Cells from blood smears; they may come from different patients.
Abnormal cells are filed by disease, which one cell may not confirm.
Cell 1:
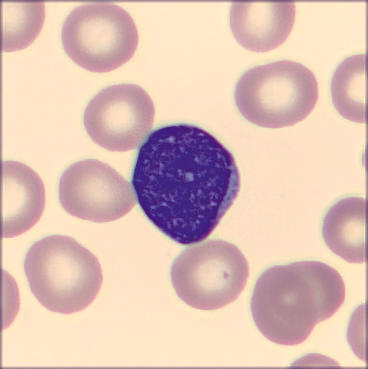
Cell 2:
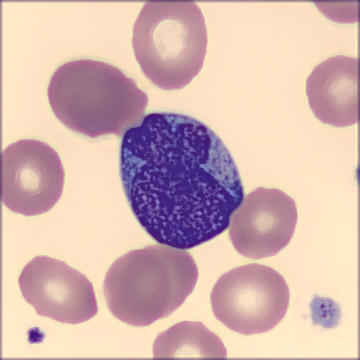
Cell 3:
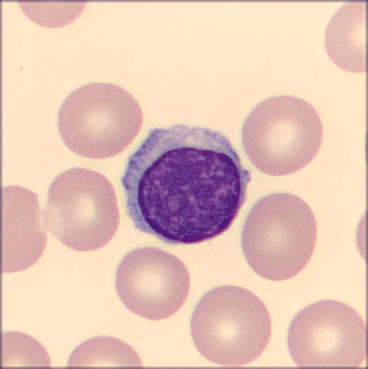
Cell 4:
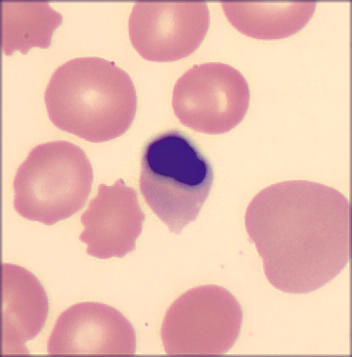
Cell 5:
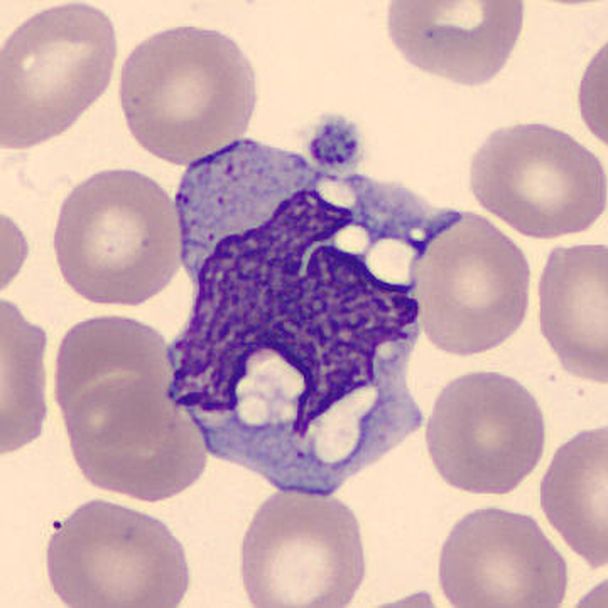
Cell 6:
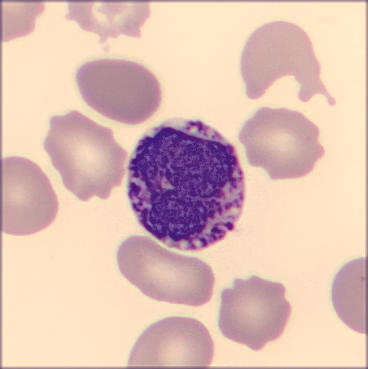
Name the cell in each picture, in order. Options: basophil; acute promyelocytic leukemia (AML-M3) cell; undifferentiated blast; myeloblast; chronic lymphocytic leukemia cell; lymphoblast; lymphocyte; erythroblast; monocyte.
Cell 1: lymphoblast
Cell 2: myeloblast
Cell 3: lymphocyte
Cell 4: erythroblast
Cell 5: monocyte
Cell 6: basophil